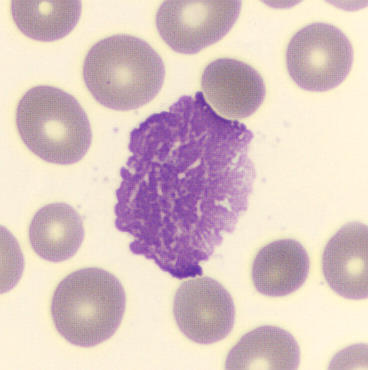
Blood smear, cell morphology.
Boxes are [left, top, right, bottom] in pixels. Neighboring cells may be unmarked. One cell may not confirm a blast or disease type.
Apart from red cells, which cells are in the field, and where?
Lysed cell: [111, 92, 257, 280]